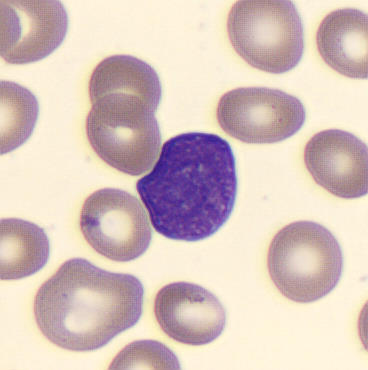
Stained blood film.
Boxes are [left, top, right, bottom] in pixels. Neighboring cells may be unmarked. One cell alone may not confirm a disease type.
[136, 127, 241, 243]: lymphoblast